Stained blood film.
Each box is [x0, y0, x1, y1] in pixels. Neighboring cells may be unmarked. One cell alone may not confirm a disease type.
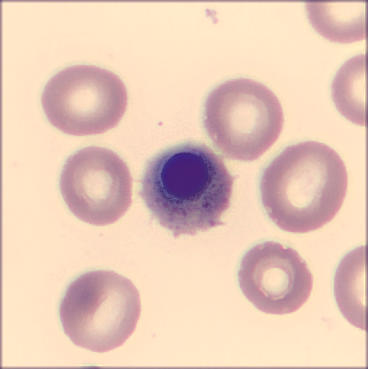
[139, 140, 232, 236]: erythroblast